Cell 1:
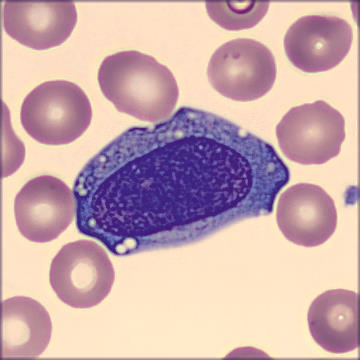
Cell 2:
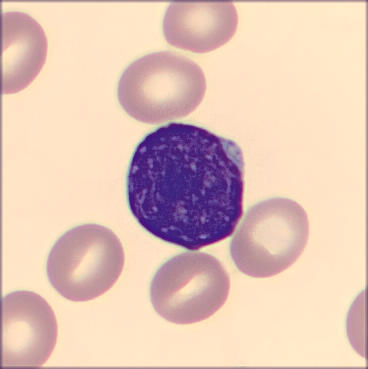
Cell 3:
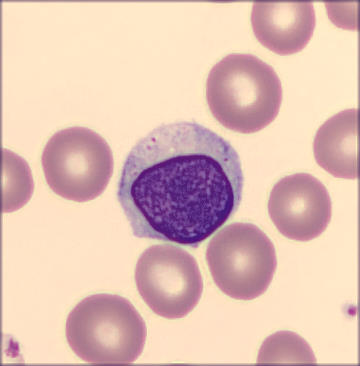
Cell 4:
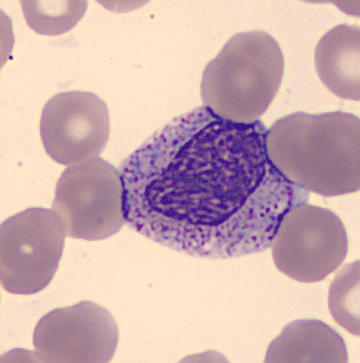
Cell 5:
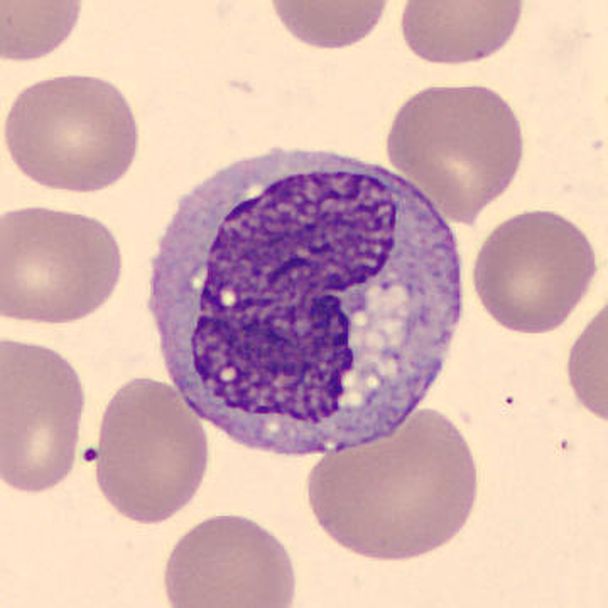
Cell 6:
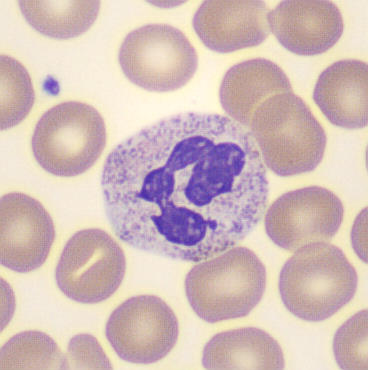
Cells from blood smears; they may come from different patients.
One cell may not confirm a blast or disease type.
Cell 1: lymphoblast
Cell 2: lymphoblast
Cell 3: large granular lymphocyte
Cell 4: myelocyte
Cell 5: monocyte
Cell 6: neutrophil